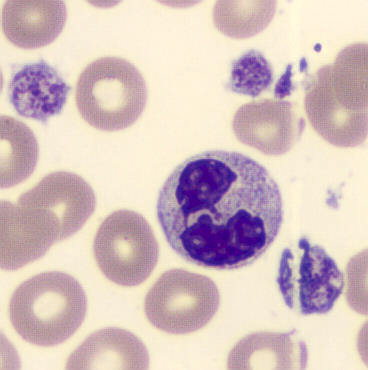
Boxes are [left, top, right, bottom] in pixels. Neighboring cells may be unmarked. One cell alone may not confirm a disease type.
Peripheral blood smear.
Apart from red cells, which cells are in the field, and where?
3 cells are marked: giant platelet (2) and neutrophil (1).
Neutrophil: [163, 132, 289, 264]
Giant platelet: [198, 27, 269, 107]
Giant platelet: [262, 241, 339, 316]